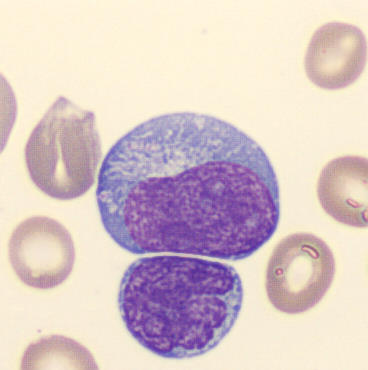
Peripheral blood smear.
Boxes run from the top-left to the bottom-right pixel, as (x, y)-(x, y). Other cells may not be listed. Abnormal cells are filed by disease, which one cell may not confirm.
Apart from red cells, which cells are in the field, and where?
Hyperbasophilic/activated lymphocyte: (92, 105)-(285, 264)
Lymphocyte: (100, 248)-(236, 352)